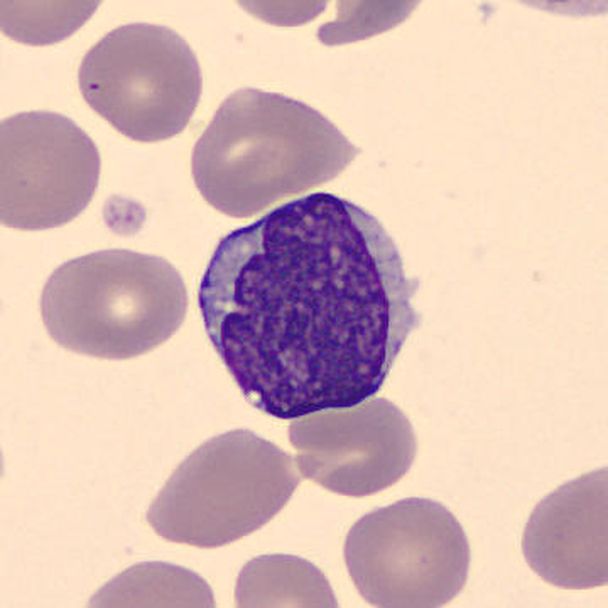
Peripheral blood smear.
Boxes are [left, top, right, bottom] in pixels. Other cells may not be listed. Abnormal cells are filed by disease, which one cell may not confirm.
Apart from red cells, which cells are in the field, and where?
Marginal zone lymphoma cell: [197, 191, 422, 428]